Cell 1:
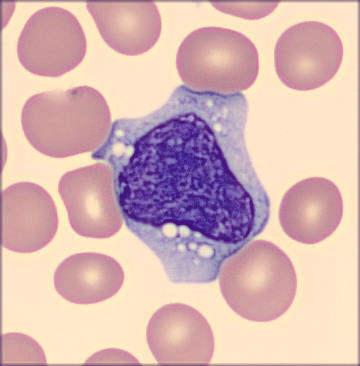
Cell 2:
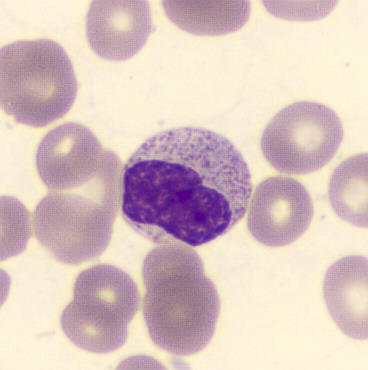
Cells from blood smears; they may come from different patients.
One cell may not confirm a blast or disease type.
Cell 1: marginal zone lymphoma cell
Cell 2: metamyelocyte